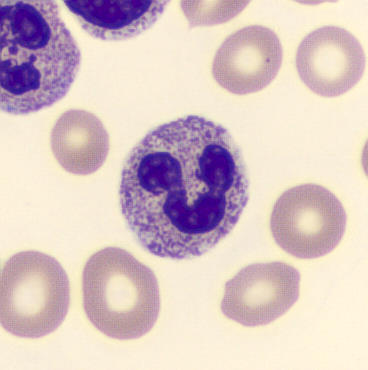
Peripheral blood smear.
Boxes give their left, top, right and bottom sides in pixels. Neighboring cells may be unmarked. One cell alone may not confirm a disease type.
Neutrophil: left=0, top=0, right=95, bottom=128
Neutrophil: left=115, top=113, right=253, bottom=262